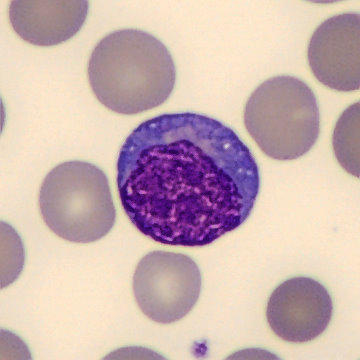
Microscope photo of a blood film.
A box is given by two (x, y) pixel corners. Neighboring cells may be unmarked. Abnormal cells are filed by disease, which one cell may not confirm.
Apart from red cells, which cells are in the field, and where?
Hyperbasophilic/activated lymphocyte: (113, 107)-(263, 250)